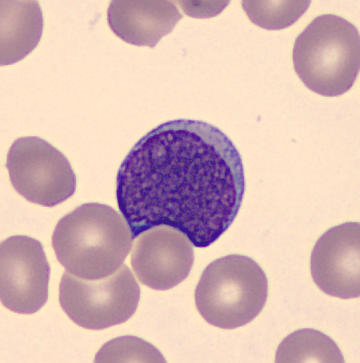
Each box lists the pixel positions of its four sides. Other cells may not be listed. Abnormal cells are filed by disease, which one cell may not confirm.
Peripheral blood smear.
Lymphoblast: left=113, top=117, right=248, bottom=249